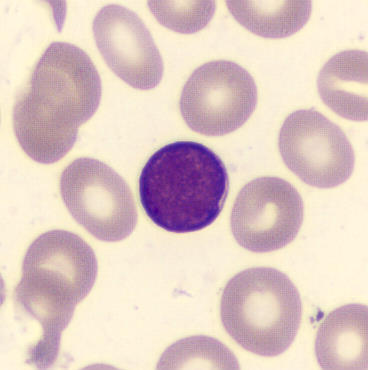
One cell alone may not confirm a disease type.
Peripheral blood smear.
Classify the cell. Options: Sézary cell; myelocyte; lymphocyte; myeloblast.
This is a lymphocyte.